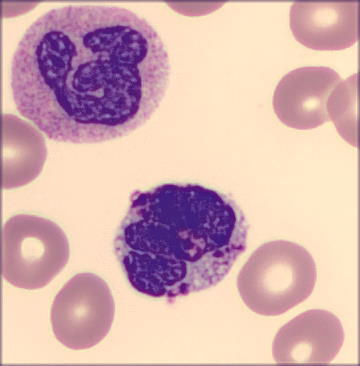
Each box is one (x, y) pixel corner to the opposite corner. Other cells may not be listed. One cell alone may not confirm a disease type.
Peripheral blood smear.
(0, 2) to (170, 158): neutrophil
(113, 178) to (249, 303): basophil